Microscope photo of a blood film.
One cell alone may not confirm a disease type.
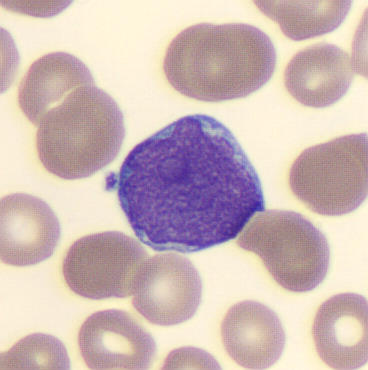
Classified as an undifferentiated blast.